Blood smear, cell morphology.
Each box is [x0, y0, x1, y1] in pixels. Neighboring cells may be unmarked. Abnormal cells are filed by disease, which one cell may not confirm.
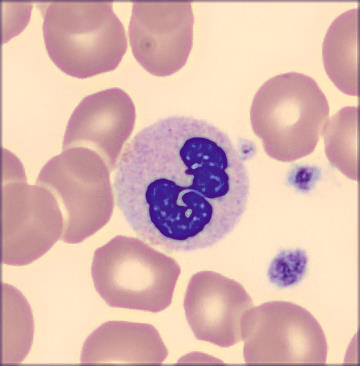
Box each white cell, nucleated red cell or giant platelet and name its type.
Neutrophil: [114, 114, 251, 256]